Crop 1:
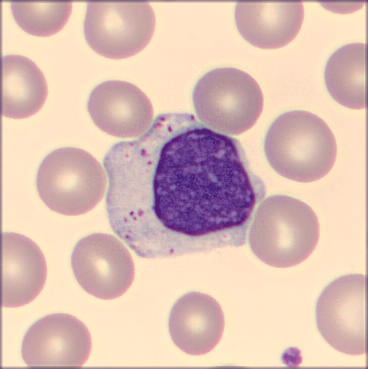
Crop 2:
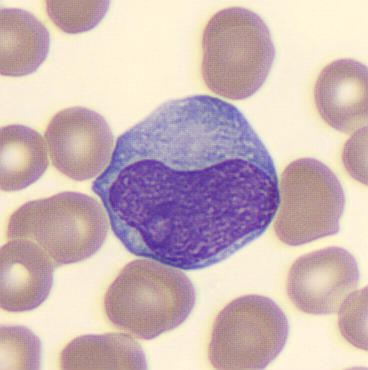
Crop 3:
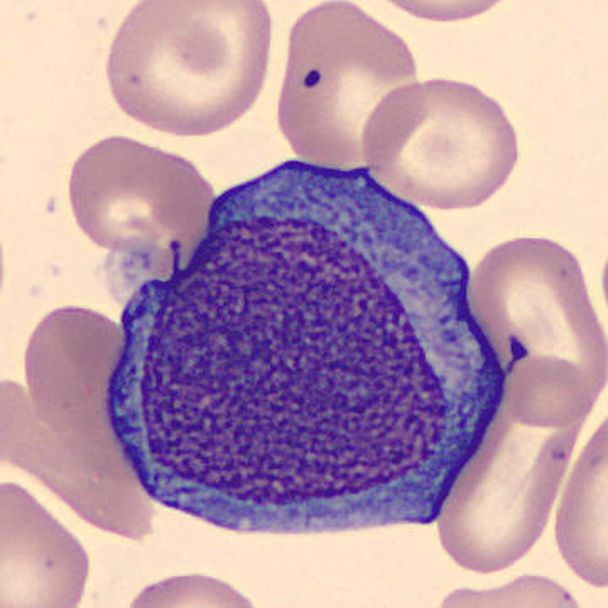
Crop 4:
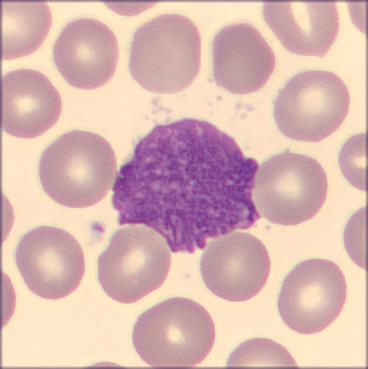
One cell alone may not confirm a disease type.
Stained blood films; one typed cell per picture, not always from one patient.
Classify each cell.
Crop 1: large granular lymphocyte
Crop 2: hyperbasophilic/activated lymphocyte
Crop 3: erythroblast
Crop 4: lysed cell